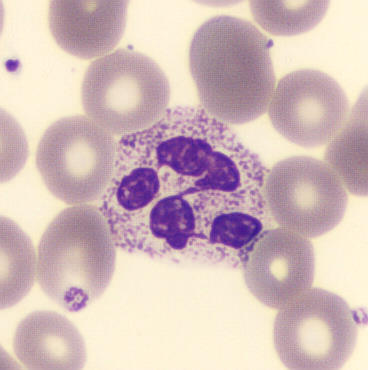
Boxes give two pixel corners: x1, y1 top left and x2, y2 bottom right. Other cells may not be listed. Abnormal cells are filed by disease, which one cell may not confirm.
Microscope photo of a blood film.
x1=97 y1=104 x2=266 y2=272: neutrophil